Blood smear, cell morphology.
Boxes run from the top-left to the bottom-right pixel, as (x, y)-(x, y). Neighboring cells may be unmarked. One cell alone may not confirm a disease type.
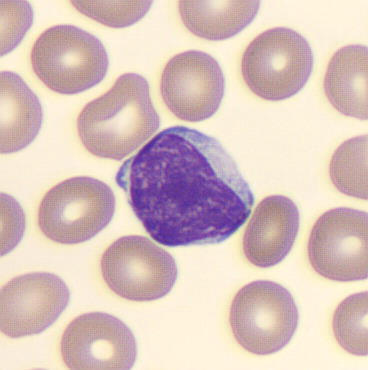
Chronic lymphocytic leukemia cell: (124, 123)-(256, 251)